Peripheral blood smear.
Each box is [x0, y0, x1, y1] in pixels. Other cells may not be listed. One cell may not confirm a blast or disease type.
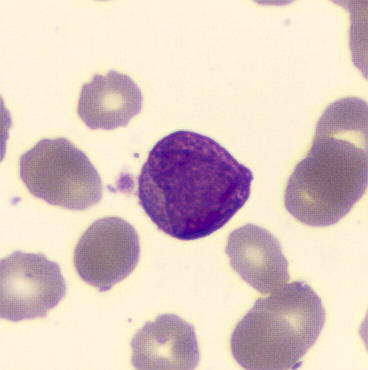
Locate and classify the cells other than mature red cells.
Acute promyelocytic leukemia (AML-M3) cell: [137, 126, 253, 241]